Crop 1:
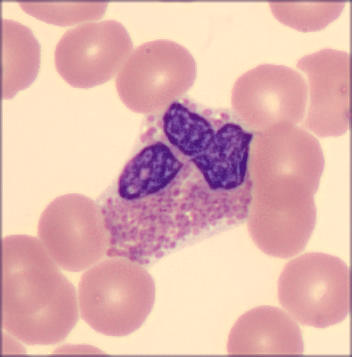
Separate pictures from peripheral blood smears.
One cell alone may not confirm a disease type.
Eosinophil.
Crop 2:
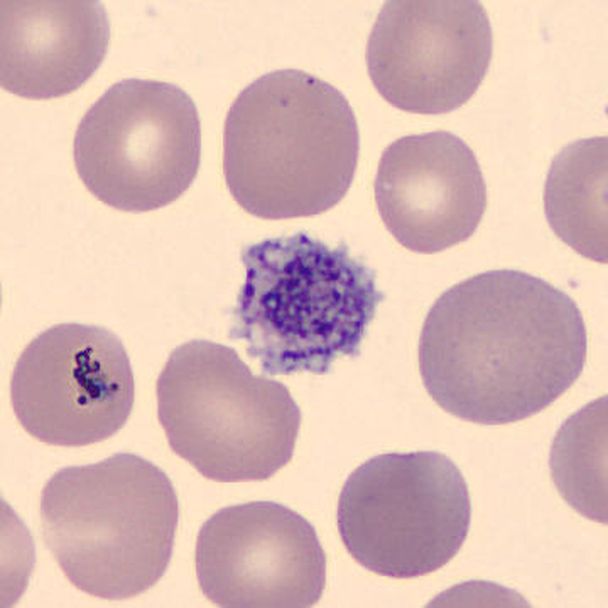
Giant platelet.